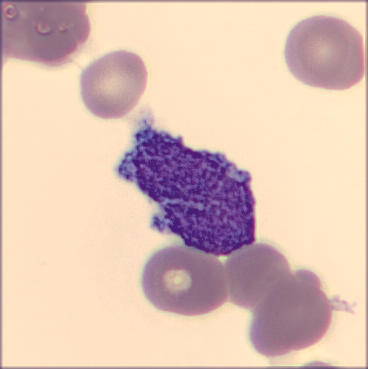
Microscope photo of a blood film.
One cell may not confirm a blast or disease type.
The cell is an undifferentiated blast.